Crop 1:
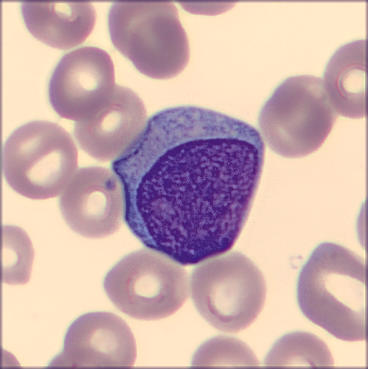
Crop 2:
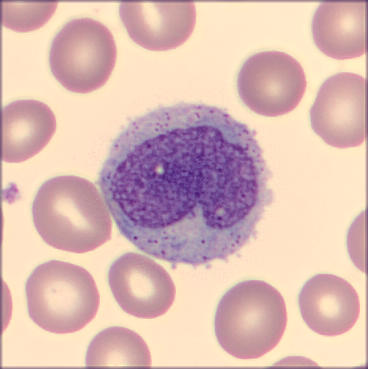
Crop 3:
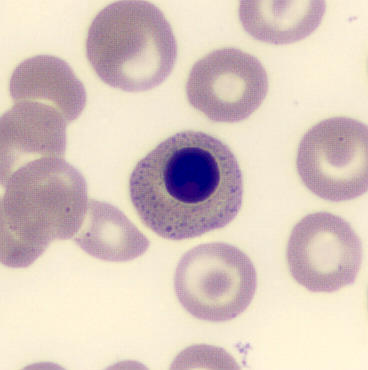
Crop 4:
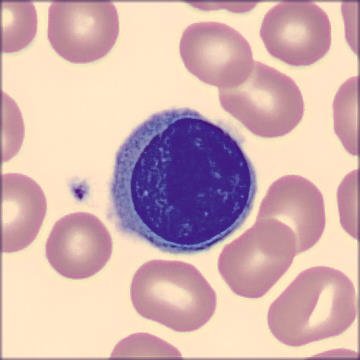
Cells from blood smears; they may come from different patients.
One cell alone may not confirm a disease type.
Crop 1: myeloblast
Crop 2: monocyte
Crop 3: erythroblast
Crop 4: Sézary cell